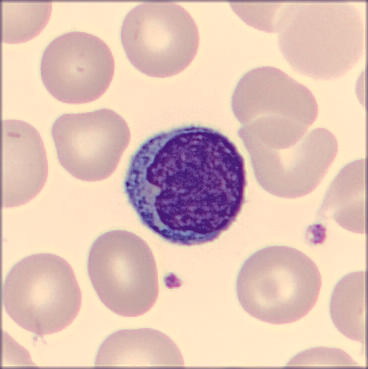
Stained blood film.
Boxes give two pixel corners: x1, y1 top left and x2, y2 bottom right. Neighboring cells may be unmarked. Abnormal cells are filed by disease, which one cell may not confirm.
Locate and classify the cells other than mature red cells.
Lymphocyte: x1=122 y1=122 x2=248 y2=247